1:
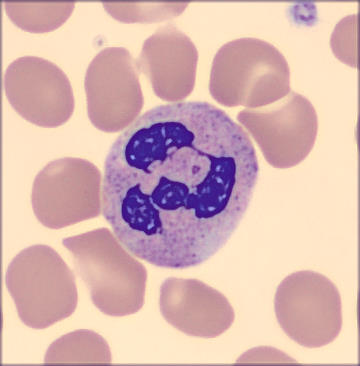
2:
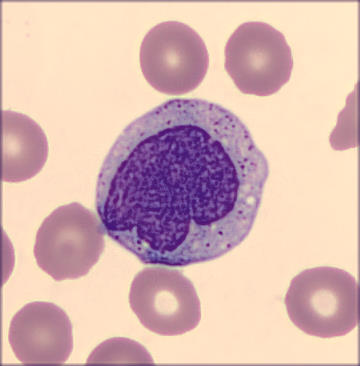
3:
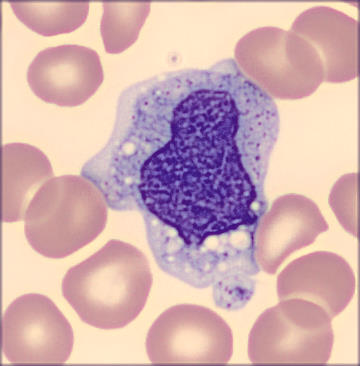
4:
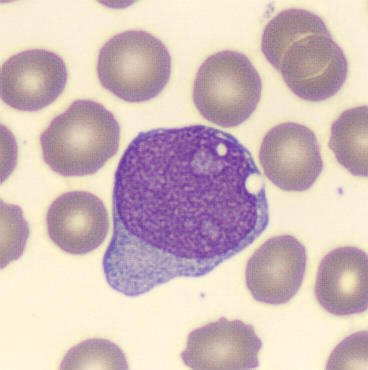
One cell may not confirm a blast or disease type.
Stained blood films; one typed cell per picture, not always from one patient.
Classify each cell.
1: neutrophil
2: monocyte
3: monocyte
4: undifferentiated blast